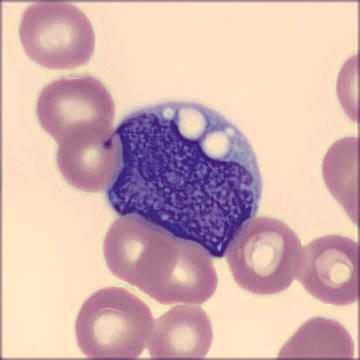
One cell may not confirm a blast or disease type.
Microscope photo of a blood film.
This is an undifferentiated blast.